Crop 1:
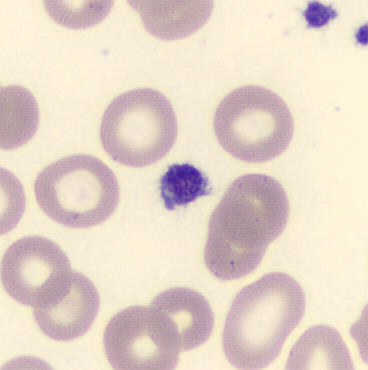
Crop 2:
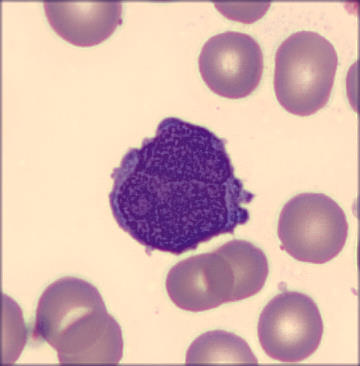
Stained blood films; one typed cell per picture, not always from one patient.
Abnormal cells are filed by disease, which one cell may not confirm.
Crop 1: giant platelet
Crop 2: acute promyelocytic leukemia (AML-M3) cell